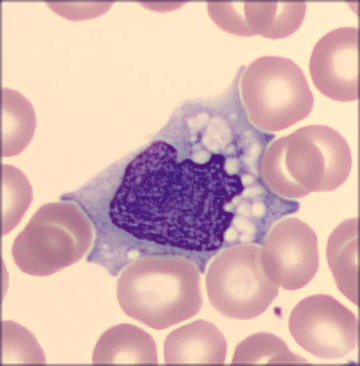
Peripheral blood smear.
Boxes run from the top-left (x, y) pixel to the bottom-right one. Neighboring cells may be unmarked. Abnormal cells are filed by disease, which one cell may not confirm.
(69, 98) to (293, 280): monocyte